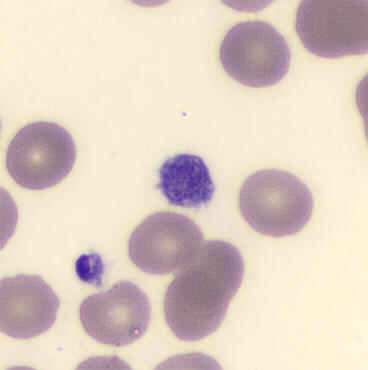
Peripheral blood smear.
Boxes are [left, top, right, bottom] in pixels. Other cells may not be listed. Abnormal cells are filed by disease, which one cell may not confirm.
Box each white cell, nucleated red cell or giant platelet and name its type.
Giant platelet: [154, 151, 216, 208]